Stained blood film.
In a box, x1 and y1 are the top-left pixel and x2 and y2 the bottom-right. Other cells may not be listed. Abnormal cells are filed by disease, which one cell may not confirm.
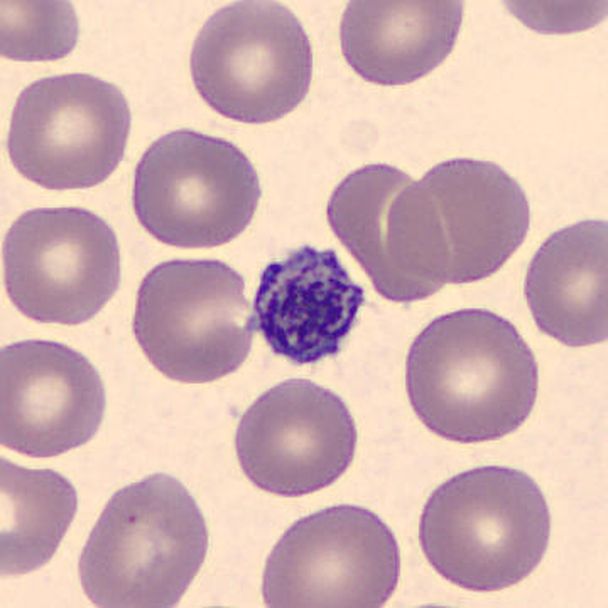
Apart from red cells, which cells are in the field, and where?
Giant platelet: x1=253 y1=246 x2=362 y2=364